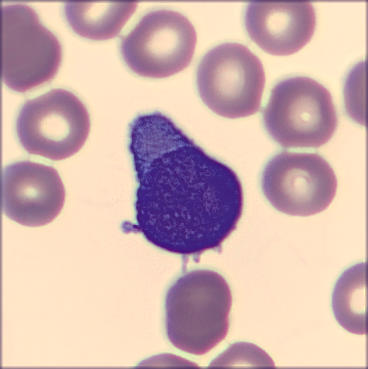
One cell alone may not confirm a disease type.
Peripheral blood smear.
The cell is a lymphoblast.